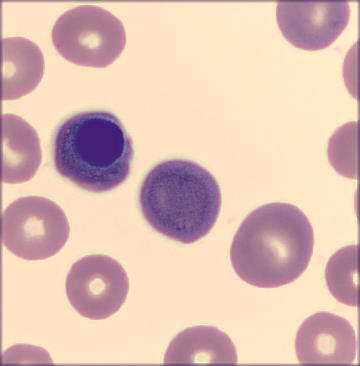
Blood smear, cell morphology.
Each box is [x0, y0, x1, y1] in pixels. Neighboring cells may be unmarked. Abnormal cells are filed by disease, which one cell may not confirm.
Erythroblast: [51, 108, 136, 191]